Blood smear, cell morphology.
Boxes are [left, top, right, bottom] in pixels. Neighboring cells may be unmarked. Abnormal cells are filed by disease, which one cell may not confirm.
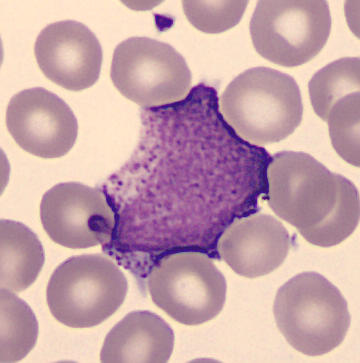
[97, 85, 267, 280]: myelocyte